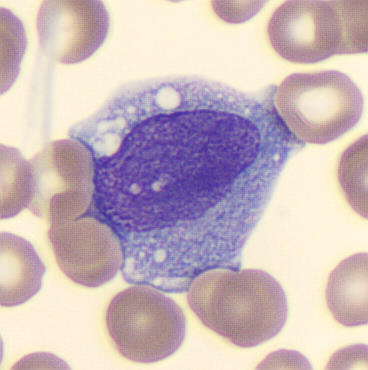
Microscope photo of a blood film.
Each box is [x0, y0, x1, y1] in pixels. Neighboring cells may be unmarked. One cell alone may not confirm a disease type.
Monoblast: [71, 66, 298, 294]